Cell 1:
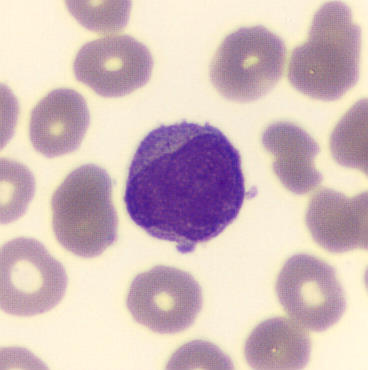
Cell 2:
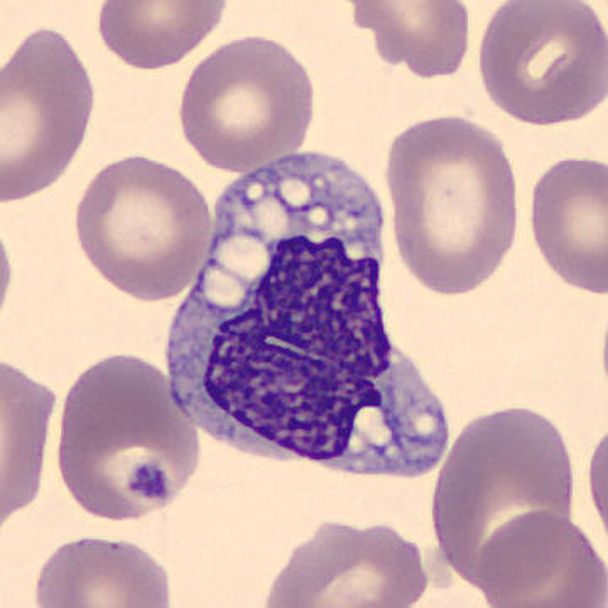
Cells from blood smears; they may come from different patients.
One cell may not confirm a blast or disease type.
Cell 1: acute promyelocytic leukemia (AML-M3) cell
Cell 2: monocyte